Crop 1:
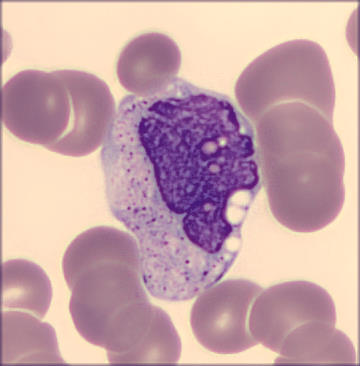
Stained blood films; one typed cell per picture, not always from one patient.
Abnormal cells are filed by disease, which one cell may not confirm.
Monocyte.
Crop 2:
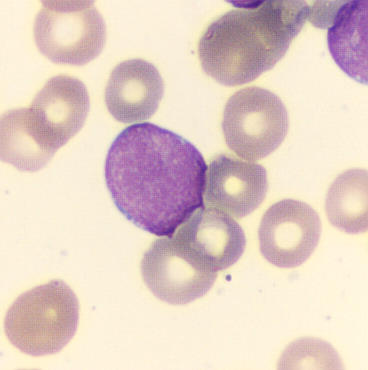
Lymphoblast.
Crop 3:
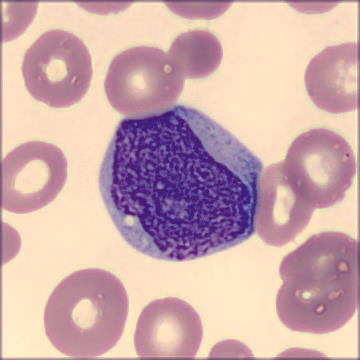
Undifferentiated blast.
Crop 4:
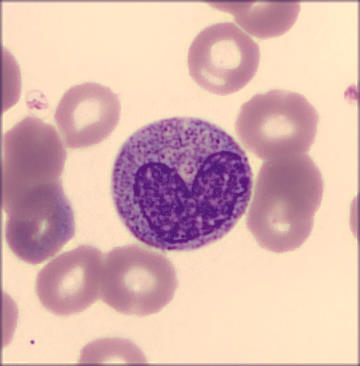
Metamyelocyte.